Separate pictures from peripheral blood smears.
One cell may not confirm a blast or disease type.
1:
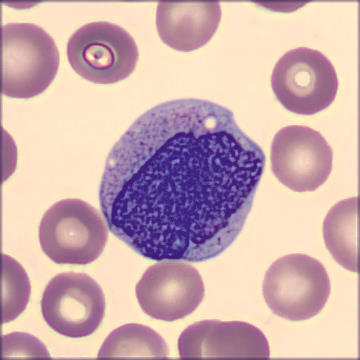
Acute promyelocytic leukemia (AML-M3) cell.
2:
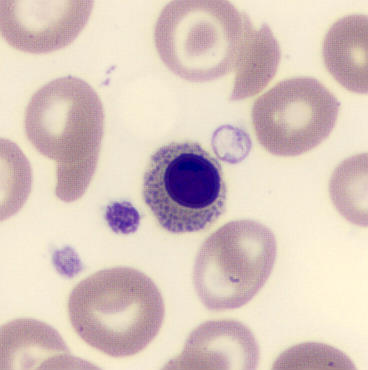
Erythroblast.
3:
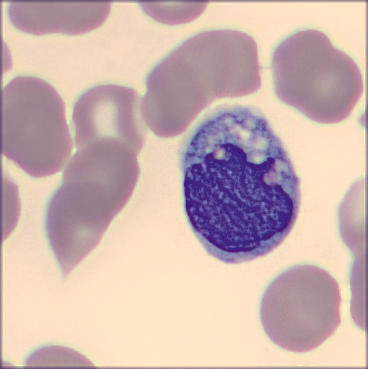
Monocyte.